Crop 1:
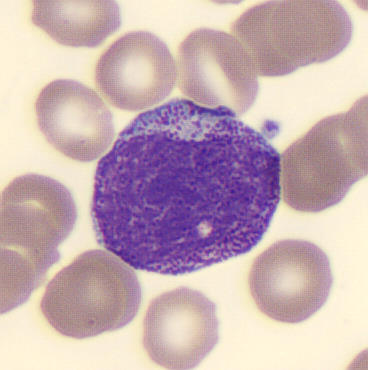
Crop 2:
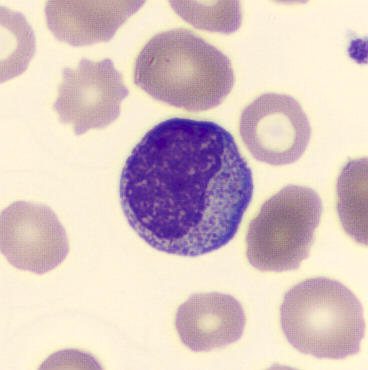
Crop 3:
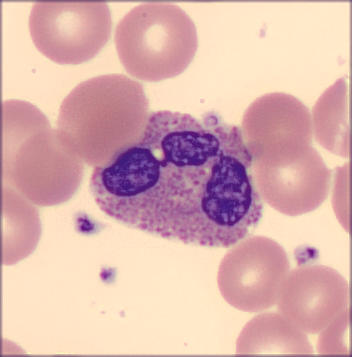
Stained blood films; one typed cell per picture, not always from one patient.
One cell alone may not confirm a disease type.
Crop 1: promyelocyte
Crop 2: myelocyte
Crop 3: eosinophil